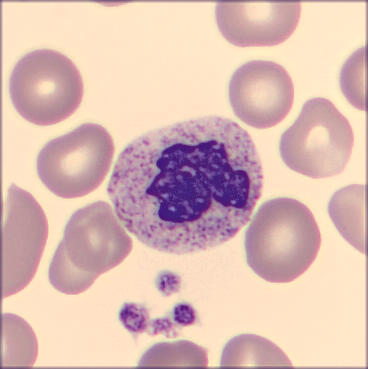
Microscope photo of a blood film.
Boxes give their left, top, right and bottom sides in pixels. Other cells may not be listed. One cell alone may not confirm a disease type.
Neutrophil: left=107, top=114, right=264, bottom=257